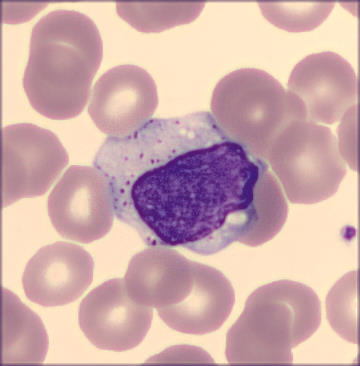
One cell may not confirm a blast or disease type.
Microscope photo of a blood film.
This is a large granular lymphocyte.